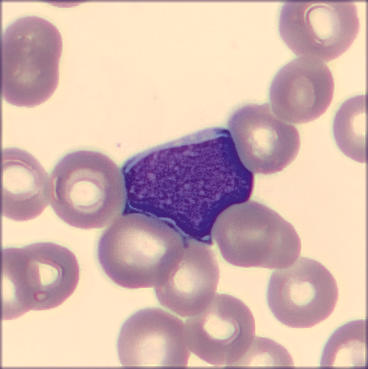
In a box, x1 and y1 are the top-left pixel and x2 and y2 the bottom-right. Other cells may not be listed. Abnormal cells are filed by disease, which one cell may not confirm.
Peripheral blood smear.
Undifferentiated blast: x1=121 y1=125 x2=252 y2=244